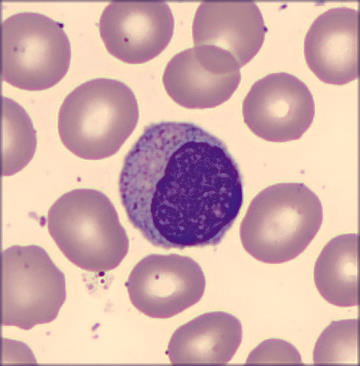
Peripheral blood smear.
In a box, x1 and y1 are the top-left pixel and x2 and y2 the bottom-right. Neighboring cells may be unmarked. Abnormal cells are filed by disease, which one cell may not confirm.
Large granular lymphocyte: x1=116 y1=120 x2=244 y2=250